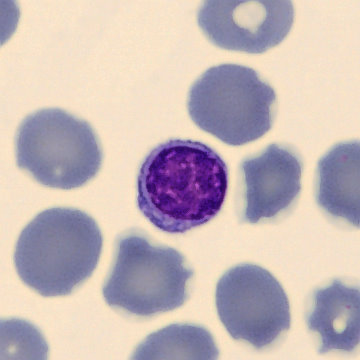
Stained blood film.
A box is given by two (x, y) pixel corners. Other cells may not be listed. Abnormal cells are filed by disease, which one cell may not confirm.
Chronic lymphocytic leukemia cell: (133, 135)-(231, 235)